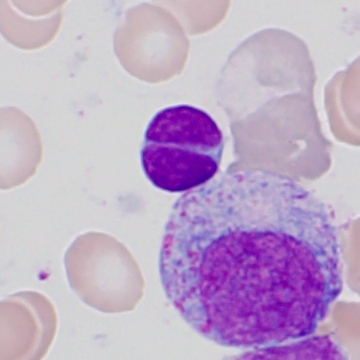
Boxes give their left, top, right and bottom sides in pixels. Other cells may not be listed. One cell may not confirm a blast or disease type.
Stained blood film.
left=138, top=100, right=226, bottom=193: follicular lymphoma cell
left=150, top=185, right=347, bottom=337: promyelocyte